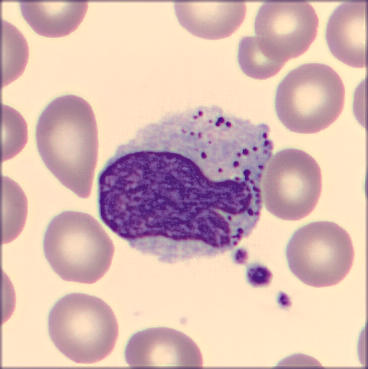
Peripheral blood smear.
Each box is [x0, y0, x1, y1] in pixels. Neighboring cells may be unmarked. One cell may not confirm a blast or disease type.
Large granular lymphocyte: [95, 106, 267, 265]